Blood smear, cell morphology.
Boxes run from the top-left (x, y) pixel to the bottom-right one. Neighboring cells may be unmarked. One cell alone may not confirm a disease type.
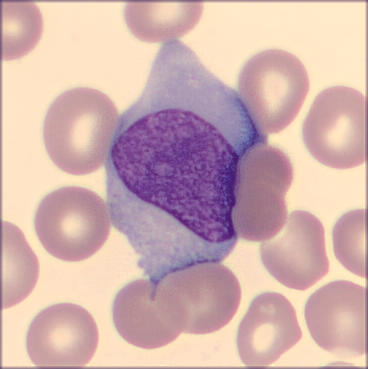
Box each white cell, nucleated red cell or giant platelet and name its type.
Hyperbasophilic/activated lymphocyte: (103, 45) to (264, 280)